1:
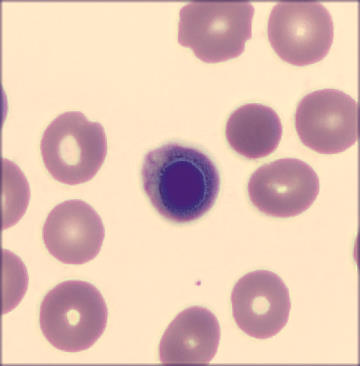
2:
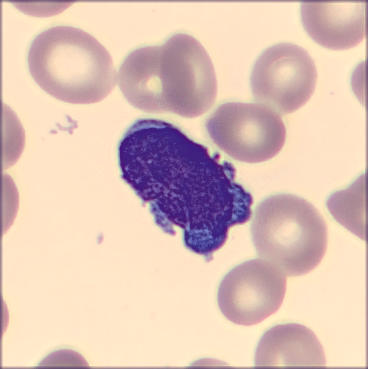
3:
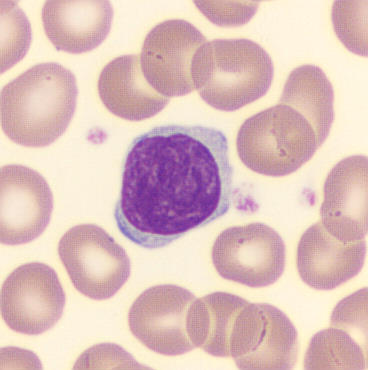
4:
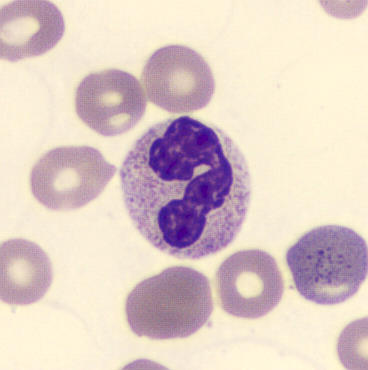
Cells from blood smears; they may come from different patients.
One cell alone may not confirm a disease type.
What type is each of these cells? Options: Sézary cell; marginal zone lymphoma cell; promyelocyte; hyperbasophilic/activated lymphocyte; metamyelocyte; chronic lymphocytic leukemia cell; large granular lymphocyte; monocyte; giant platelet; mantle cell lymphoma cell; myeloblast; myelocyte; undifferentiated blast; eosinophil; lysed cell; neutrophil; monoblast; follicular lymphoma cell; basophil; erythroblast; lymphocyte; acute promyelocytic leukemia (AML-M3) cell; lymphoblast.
1: erythroblast
2: acute promyelocytic leukemia (AML-M3) cell
3: Sézary cell
4: neutrophil